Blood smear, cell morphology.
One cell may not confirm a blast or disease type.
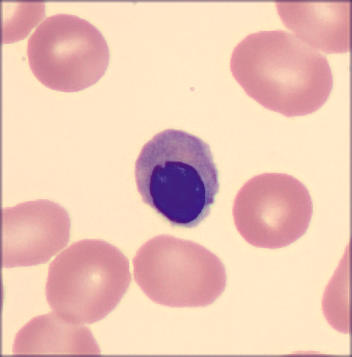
Cell type: erythroblast.